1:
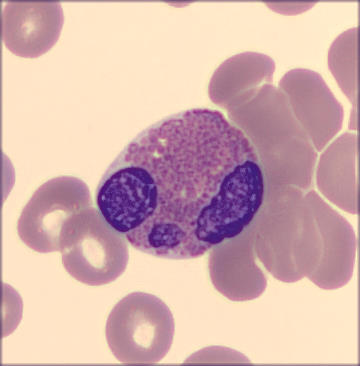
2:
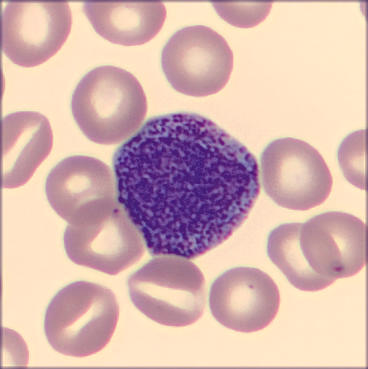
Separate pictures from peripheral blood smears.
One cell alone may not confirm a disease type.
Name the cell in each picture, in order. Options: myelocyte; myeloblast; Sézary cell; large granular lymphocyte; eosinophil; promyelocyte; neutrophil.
1: eosinophil
2: myeloblast